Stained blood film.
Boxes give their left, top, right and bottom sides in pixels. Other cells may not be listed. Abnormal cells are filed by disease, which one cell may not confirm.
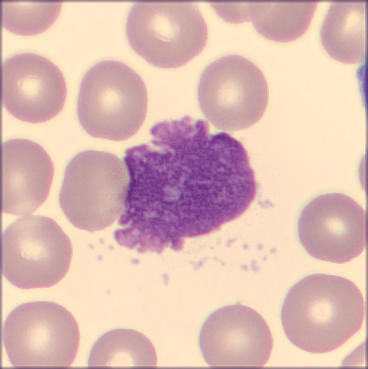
Lysed cell: left=113, top=115, right=258, bottom=255